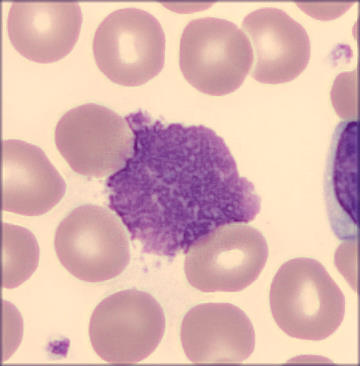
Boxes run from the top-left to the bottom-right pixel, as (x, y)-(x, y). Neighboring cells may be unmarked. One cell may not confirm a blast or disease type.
Microscope photo of a blood film.
(102, 111)-(254, 258): lysed cell